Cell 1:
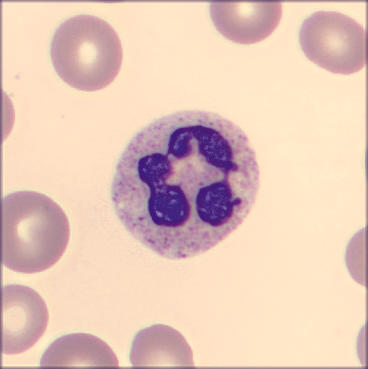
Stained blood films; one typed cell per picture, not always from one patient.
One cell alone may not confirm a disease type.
Neutrophil.
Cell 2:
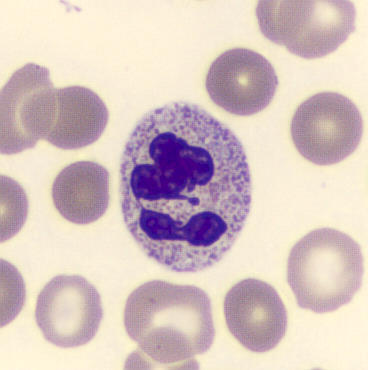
Neutrophil.
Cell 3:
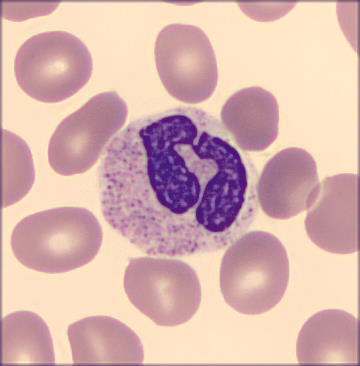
Neutrophil.